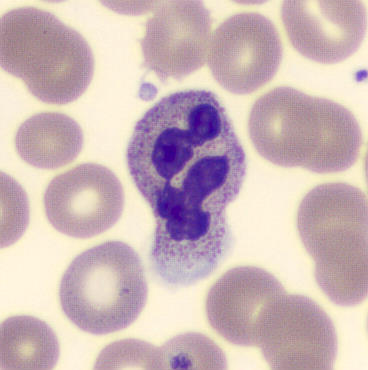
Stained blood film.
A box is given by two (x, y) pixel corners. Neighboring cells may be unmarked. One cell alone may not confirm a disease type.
(124, 86)-(249, 284): neutrophil